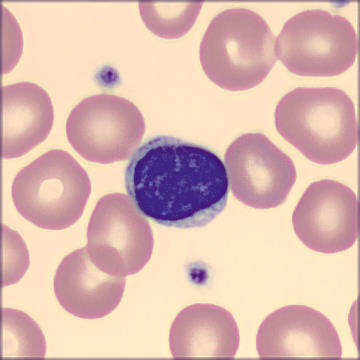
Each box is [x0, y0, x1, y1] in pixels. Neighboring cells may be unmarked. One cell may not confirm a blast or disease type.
Blood smear, cell morphology.
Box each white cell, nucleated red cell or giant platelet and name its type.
Chronic lymphocytic leukemia cell: [125, 131, 229, 229]